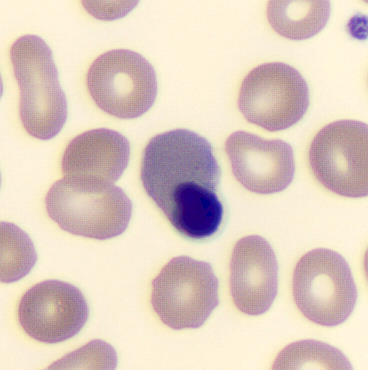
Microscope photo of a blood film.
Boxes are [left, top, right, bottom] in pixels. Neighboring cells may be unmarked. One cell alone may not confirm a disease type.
Erythroblast: [139, 125, 224, 239]